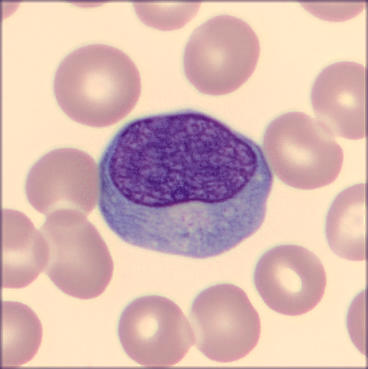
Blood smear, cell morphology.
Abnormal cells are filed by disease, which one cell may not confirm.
Hyperbasophilic/activated lymphocyte.